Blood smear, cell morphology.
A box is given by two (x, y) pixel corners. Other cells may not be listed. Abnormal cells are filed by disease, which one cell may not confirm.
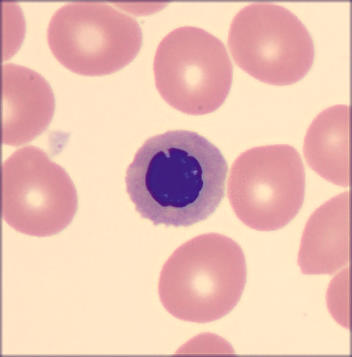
(125, 128)-(227, 228): erythroblast